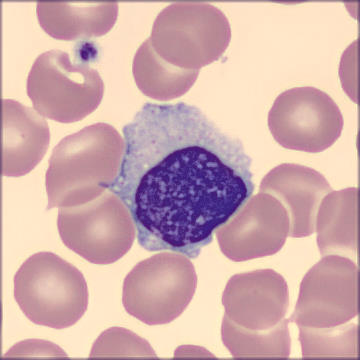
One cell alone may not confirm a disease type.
Microscope photo of a blood film.
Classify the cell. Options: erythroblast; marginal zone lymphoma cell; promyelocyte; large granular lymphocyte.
This is a large granular lymphocyte.